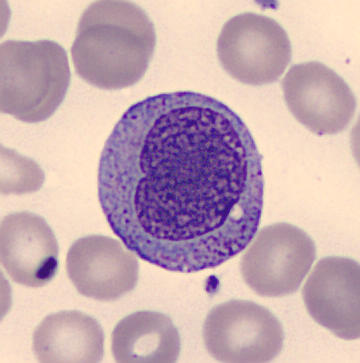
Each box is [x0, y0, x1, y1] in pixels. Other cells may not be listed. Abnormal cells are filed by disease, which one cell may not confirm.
Blood smear, cell morphology.
[93, 87, 263, 274]: monoblast